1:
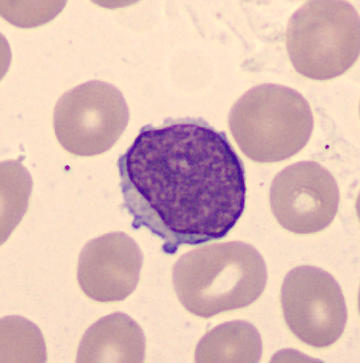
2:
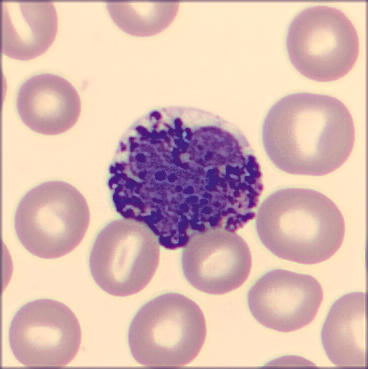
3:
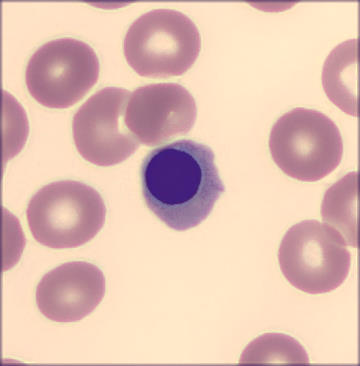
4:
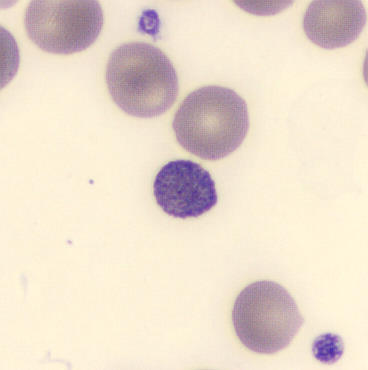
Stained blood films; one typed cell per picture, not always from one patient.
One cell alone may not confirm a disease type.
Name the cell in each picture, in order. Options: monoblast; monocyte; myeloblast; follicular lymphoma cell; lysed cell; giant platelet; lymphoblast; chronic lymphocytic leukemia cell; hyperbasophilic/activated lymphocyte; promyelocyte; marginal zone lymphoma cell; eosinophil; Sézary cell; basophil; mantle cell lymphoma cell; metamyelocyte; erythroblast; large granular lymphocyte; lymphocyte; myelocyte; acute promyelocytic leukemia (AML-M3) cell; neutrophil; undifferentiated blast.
1: mantle cell lymphoma cell
2: basophil
3: erythroblast
4: giant platelet